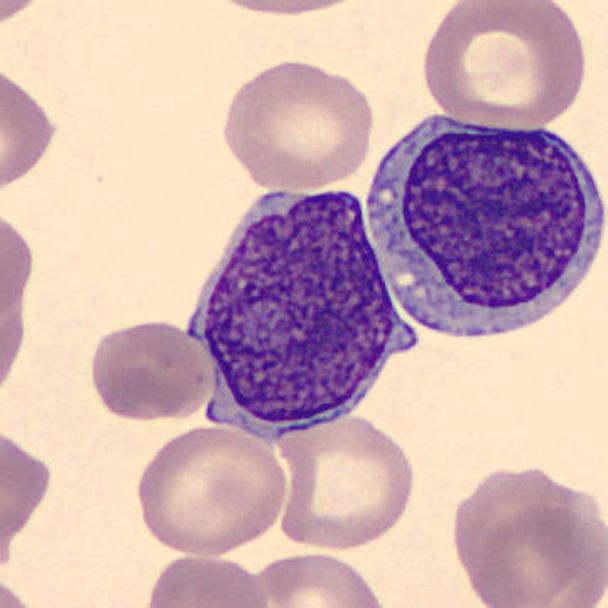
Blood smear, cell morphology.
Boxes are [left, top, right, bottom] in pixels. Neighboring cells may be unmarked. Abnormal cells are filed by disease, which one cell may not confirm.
Myeloblast: [188, 187, 401, 441]
Myeloblast: [365, 110, 605, 341]